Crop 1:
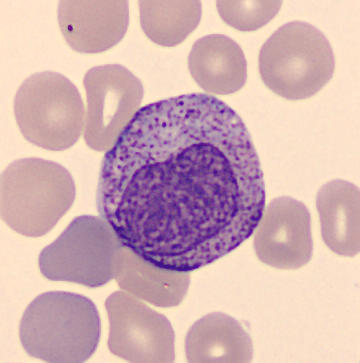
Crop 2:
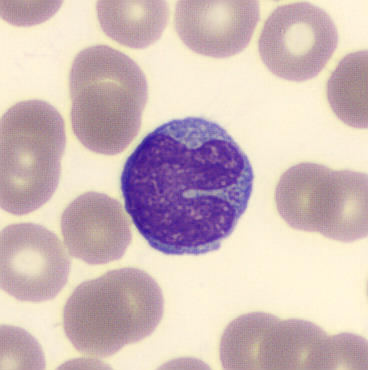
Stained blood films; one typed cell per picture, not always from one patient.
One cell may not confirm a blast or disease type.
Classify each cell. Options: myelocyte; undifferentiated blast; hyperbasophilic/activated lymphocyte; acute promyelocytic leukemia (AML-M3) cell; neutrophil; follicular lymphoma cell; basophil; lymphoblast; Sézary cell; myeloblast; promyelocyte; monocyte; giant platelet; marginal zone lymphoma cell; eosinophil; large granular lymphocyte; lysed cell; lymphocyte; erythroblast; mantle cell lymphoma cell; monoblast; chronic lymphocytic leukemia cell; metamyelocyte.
Crop 1: myelocyte
Crop 2: hyperbasophilic/activated lymphocyte